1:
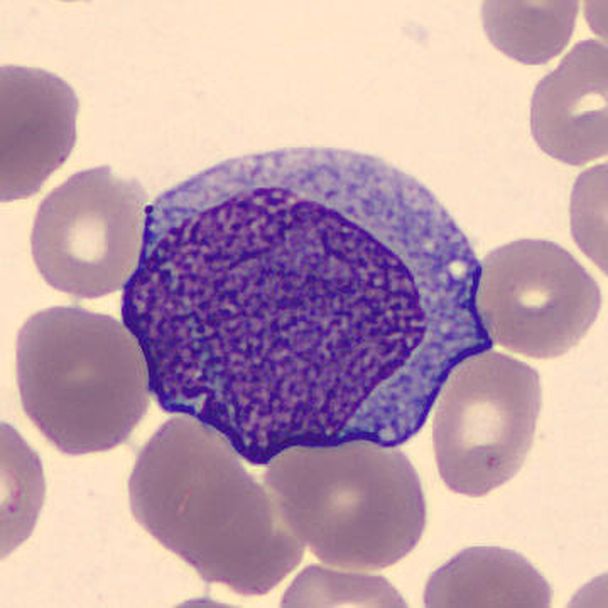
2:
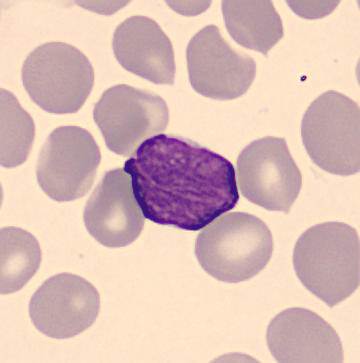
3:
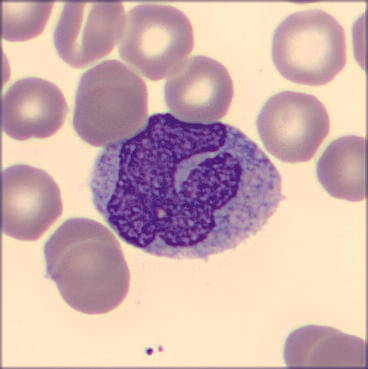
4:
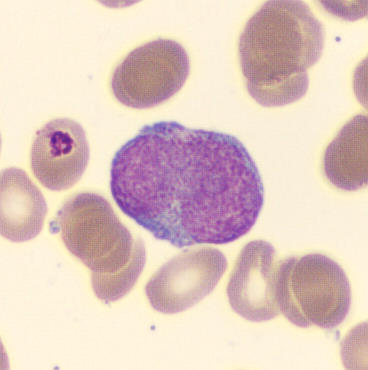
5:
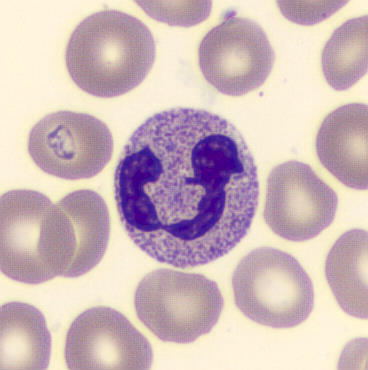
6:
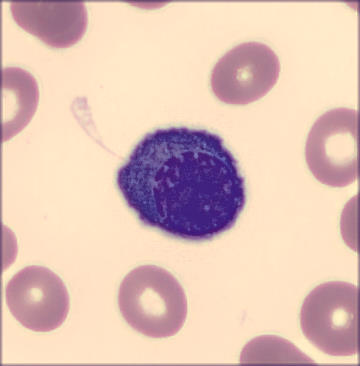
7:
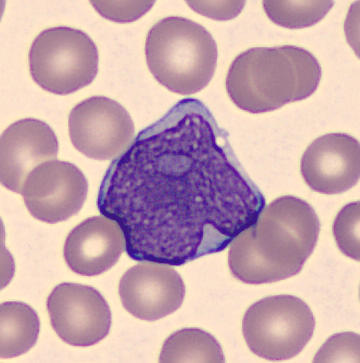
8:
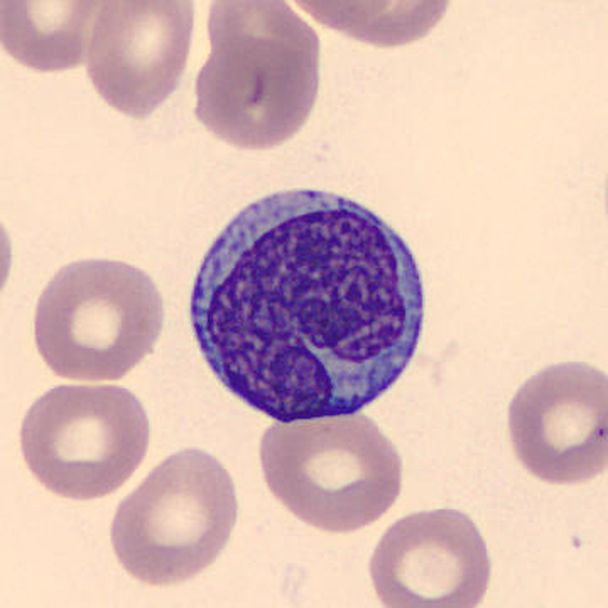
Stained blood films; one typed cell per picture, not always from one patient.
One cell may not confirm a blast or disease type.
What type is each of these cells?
1: myeloblast
2: follicular lymphoma cell
3: monocyte
4: acute promyelocytic leukemia (AML-M3) cell
5: neutrophil
6: erythroblast
7: lymphoblast
8: monoblast